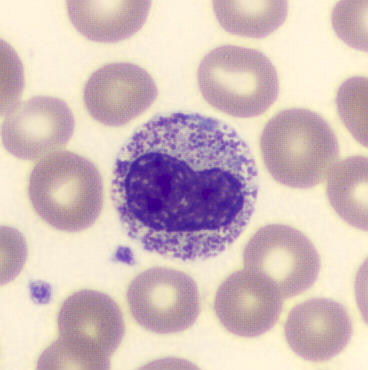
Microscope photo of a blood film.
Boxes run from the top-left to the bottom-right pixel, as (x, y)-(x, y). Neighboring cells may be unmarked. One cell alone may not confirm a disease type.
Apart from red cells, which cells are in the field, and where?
Metamyelocyte: (109, 106)-(261, 261)